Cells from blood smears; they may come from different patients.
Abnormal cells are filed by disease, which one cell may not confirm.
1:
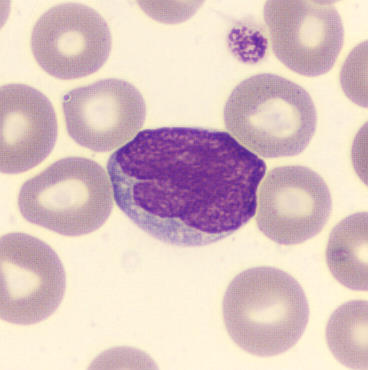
Mantle cell lymphoma cell.
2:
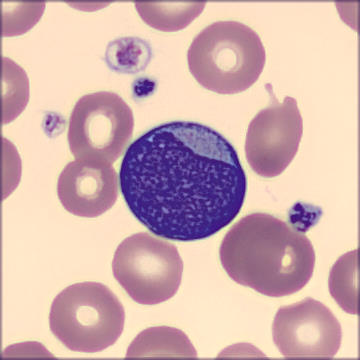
Undifferentiated blast.
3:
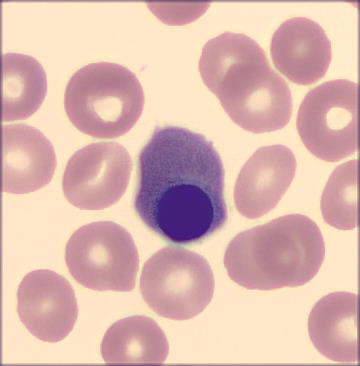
Erythroblast.
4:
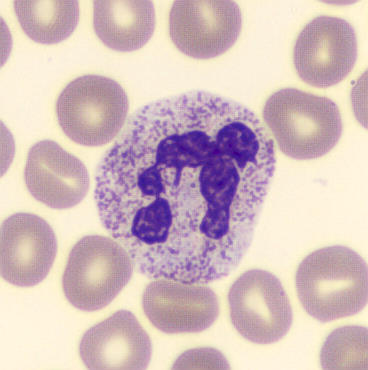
Neutrophil.